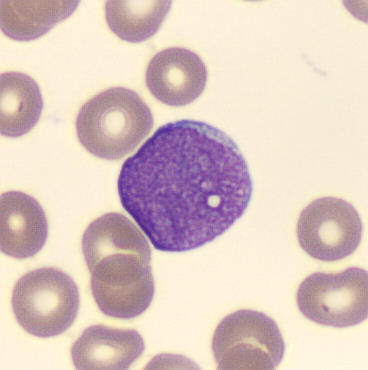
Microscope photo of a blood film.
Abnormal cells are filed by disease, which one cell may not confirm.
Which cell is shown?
Undifferentiated blast.